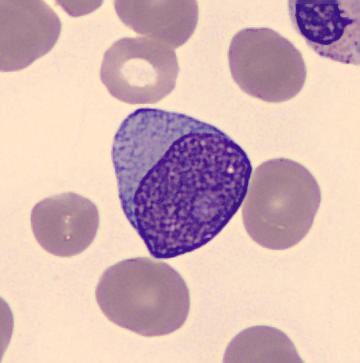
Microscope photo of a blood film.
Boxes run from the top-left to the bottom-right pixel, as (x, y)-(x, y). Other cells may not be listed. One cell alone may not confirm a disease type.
(109, 107)-(252, 260): myeloblast